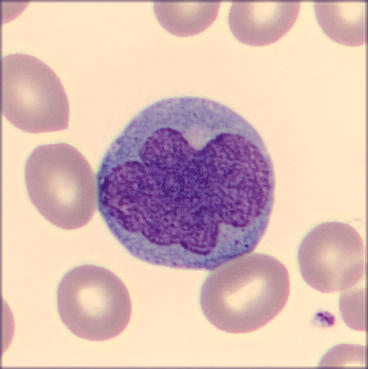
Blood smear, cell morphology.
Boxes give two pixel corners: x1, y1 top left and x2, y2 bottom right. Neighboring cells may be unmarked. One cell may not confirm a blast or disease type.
x1=92 y1=96 x2=277 y2=273: monoblast